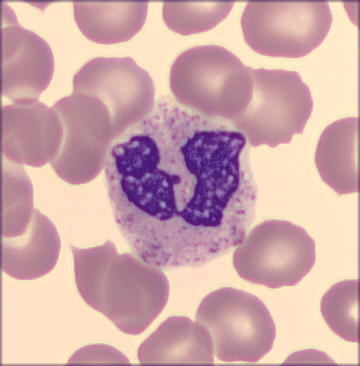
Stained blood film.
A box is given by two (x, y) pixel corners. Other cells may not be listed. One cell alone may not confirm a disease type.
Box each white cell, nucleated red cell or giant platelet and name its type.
Neutrophil: (103, 100)-(257, 269)